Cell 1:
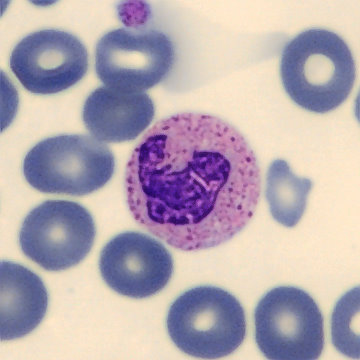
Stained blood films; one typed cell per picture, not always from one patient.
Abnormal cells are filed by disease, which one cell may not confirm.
Neutrophil.
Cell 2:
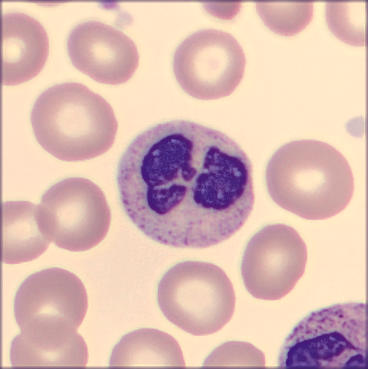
Neutrophil.